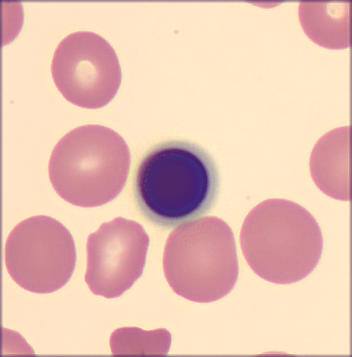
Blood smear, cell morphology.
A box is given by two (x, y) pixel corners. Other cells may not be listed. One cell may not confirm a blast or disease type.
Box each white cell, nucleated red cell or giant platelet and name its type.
Erythroblast: (133, 140)-(216, 221)